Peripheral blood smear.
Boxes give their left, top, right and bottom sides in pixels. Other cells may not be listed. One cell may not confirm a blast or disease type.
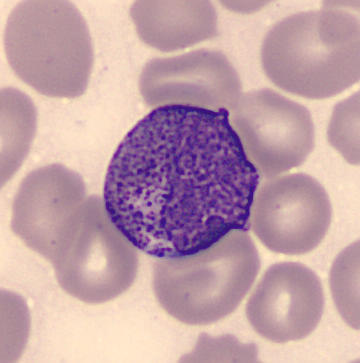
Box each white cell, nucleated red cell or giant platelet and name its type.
Promyelocyte: left=100, top=100, right=257, bottom=260